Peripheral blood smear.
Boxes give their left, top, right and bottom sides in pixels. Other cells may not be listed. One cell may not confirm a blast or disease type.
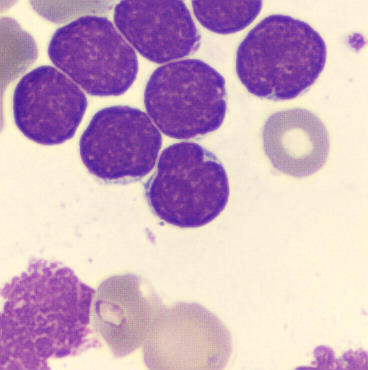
7 cells are marked: follicular lymphoma cell (6) and lysed cell (1).
left=1, top=258, right=117, bottom=370: lysed cell
left=9, top=66, right=86, bottom=146: follicular lymphoma cell
left=30, top=12, right=132, bottom=89: follicular lymphoma cell
left=77, top=103, right=162, bottom=185: follicular lymphoma cell
left=140, top=37, right=230, bottom=139: follicular lymphoma cell
left=144, top=138, right=232, bottom=231: follicular lymphoma cell
left=234, top=12, right=327, bottom=102: follicular lymphoma cell